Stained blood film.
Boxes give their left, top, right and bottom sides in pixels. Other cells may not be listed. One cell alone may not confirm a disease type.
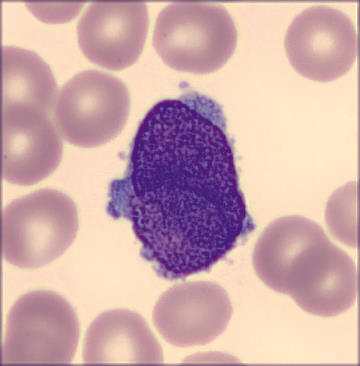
left=104, top=88, right=253, bottom=283: acute promyelocytic leukemia (AML-M3) cell